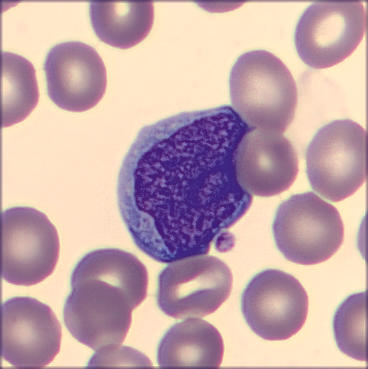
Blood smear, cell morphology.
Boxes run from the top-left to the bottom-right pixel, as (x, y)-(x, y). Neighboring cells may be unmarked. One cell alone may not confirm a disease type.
(115, 104)-(255, 262): lymphoblast